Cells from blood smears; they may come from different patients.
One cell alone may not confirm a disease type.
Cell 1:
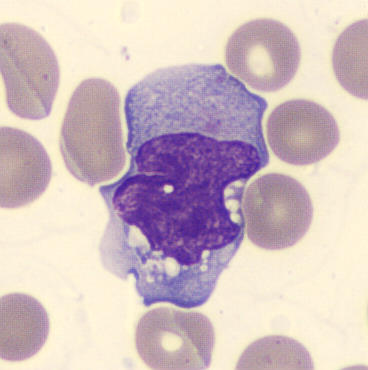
Monocyte.
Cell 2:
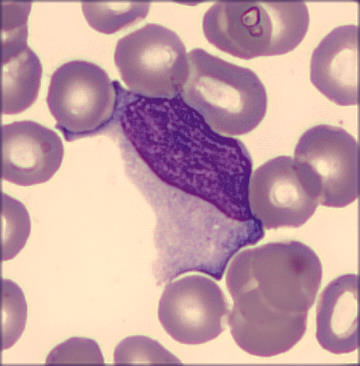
Hyperbasophilic/activated lymphocyte.